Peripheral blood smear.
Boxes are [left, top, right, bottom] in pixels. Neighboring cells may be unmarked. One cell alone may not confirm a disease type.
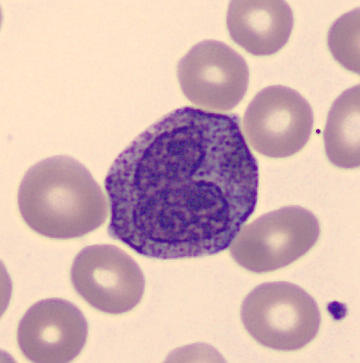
Metamyelocyte: [103, 105, 259, 261]